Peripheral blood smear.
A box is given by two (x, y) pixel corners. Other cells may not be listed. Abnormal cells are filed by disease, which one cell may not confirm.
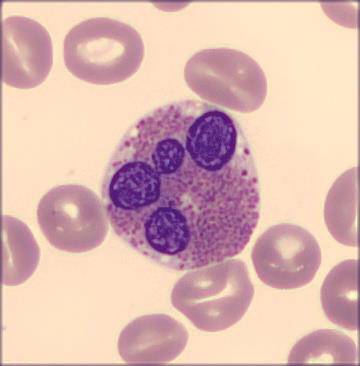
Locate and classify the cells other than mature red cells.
Eosinophil: (99, 98)-(261, 273)